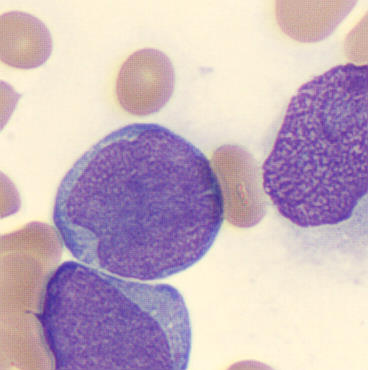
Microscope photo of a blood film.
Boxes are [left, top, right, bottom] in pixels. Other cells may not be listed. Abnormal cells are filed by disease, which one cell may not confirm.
[15, 271, 235, 370]: myeloblast
[52, 120, 227, 284]: myeloblast